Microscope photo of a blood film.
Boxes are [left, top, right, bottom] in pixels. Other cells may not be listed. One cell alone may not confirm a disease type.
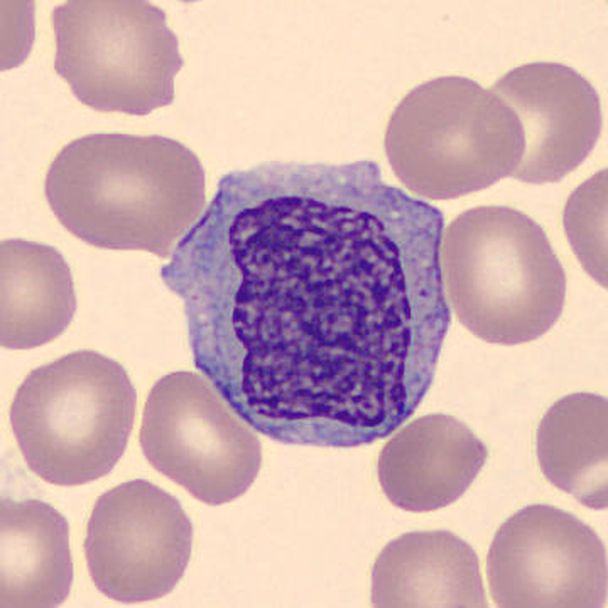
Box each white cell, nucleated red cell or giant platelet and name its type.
Monocyte: [163, 156, 456, 451]